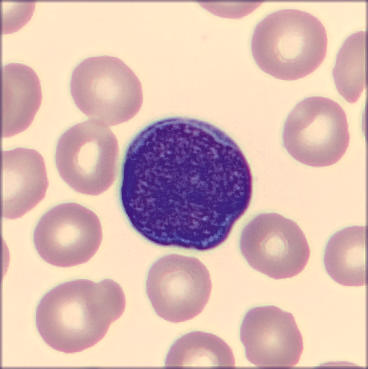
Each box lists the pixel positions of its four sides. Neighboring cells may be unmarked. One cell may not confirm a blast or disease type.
Stained blood film.
left=117, top=114, right=253, bottom=252: lymphoblast